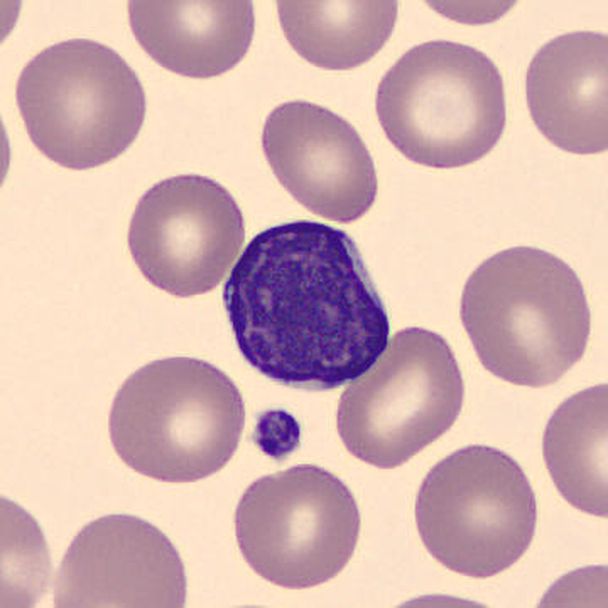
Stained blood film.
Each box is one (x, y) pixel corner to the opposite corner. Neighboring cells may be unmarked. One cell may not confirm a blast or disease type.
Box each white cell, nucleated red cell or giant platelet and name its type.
Chronic lymphocytic leukemia cell: (222, 219) to (391, 392)